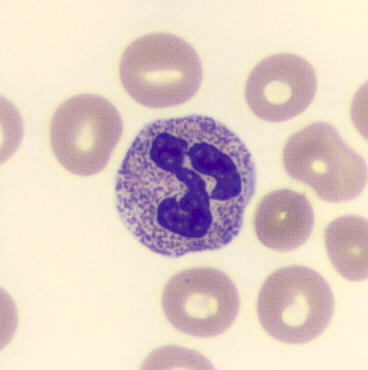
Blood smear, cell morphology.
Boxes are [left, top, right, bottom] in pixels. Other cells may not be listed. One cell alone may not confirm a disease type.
[112, 111, 259, 261]: neutrophil